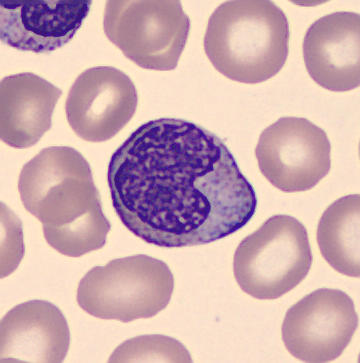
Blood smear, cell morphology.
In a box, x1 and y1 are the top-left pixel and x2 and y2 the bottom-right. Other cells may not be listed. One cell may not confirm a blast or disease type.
Metamyelocyte: x1=104 y1=115 x2=255 y2=250